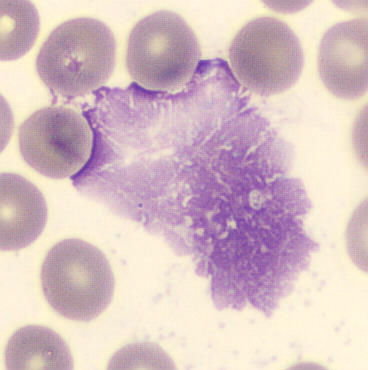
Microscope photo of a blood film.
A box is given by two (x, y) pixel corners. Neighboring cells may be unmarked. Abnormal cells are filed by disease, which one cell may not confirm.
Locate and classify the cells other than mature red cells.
Lysed cell: (73, 51)-(310, 315)